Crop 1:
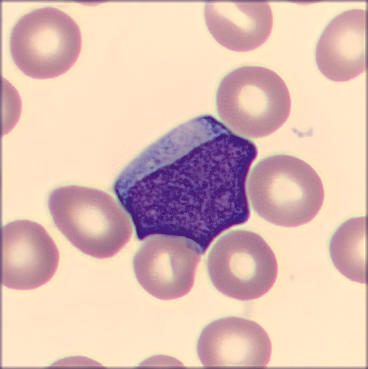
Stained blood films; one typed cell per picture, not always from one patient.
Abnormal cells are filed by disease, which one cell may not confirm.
Undifferentiated blast.
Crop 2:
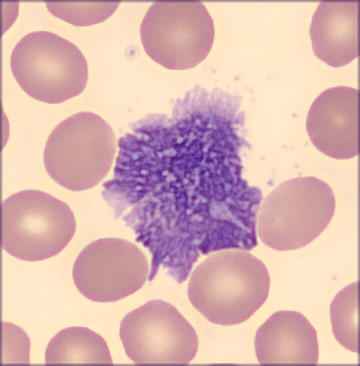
Lysed cell.
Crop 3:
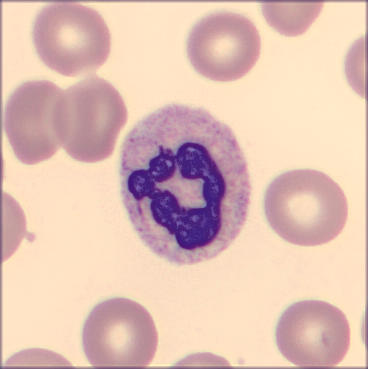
Neutrophil.